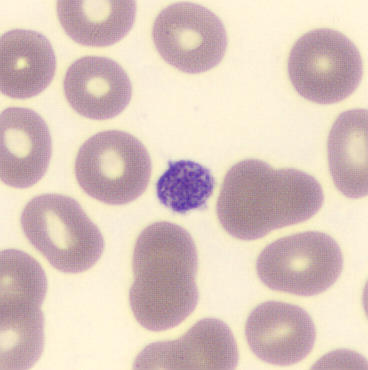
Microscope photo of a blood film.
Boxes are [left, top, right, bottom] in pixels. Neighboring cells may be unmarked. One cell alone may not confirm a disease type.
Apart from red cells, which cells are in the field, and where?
Giant platelet: [151, 140, 219, 224]